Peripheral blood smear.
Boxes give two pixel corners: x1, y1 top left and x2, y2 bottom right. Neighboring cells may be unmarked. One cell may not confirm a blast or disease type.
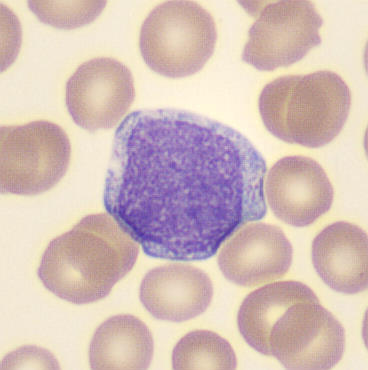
Myeloblast: x1=100 y1=101 x2=269 y2=262